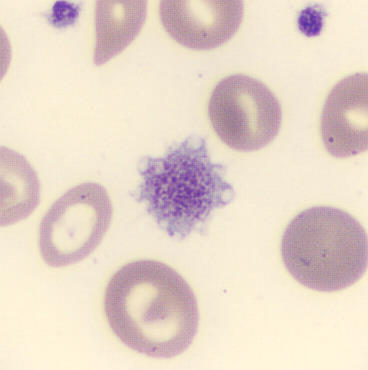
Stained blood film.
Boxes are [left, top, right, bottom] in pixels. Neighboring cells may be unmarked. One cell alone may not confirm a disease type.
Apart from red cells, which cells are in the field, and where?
Giant platelet: [132, 136, 234, 242]